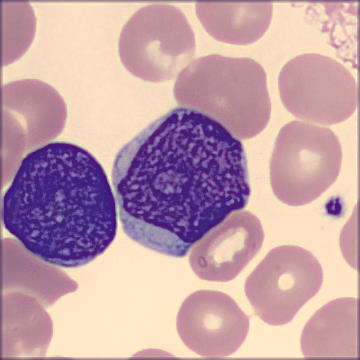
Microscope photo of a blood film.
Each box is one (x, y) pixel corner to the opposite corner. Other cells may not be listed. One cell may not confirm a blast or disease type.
Undifferentiated blast: (4, 141) to (117, 268)
Undifferentiated blast: (112, 106) to (251, 257)